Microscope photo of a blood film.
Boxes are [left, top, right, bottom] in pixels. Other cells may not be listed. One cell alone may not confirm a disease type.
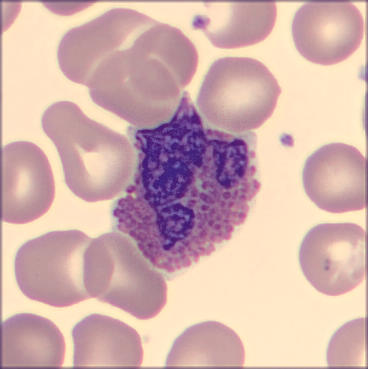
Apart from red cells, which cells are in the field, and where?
Eosinophil: [110, 99, 260, 273]